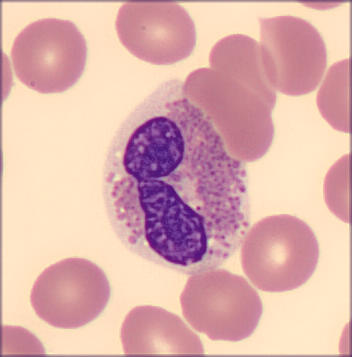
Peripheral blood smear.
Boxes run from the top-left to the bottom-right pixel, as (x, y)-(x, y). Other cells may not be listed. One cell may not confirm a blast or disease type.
Eosinophil: (100, 76)-(249, 279)